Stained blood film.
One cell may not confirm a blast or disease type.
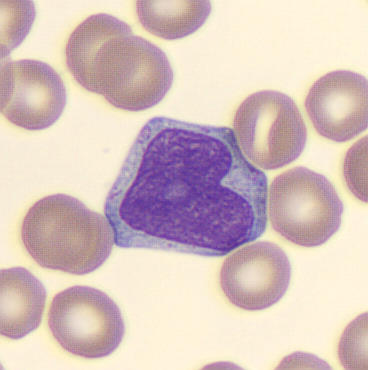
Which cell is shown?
Lymphoblast.